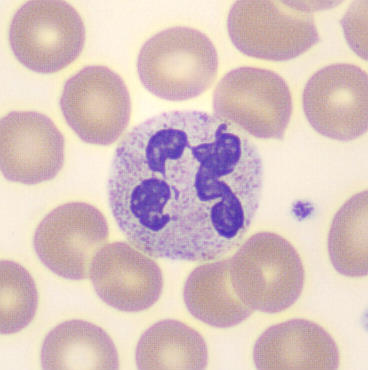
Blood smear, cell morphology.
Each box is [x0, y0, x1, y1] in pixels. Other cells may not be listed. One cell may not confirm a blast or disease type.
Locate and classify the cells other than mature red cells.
Neutrophil: [106, 105, 265, 262]